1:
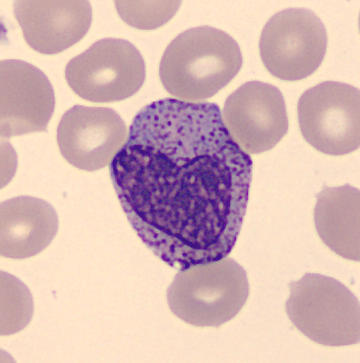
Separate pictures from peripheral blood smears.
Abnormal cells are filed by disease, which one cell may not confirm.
Metamyelocyte.
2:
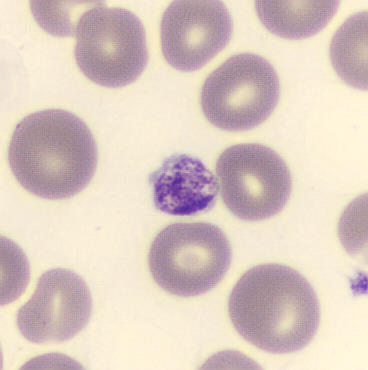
Giant platelet.
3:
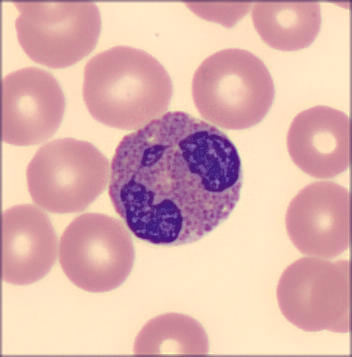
Eosinophil.
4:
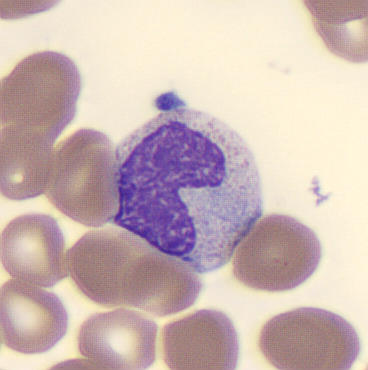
Metamyelocyte.
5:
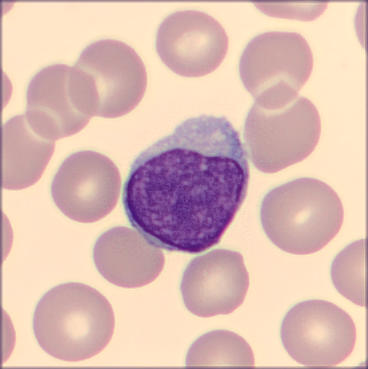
Chronic lymphocytic leukemia cell.
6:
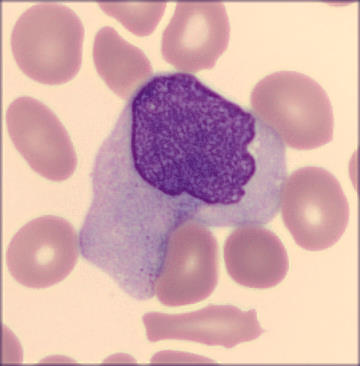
Monocyte.